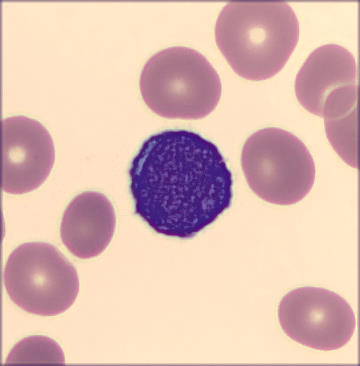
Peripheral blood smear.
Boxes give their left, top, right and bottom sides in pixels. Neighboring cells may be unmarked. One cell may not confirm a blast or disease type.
left=127, top=126, right=233, bottom=238: lymphoblast